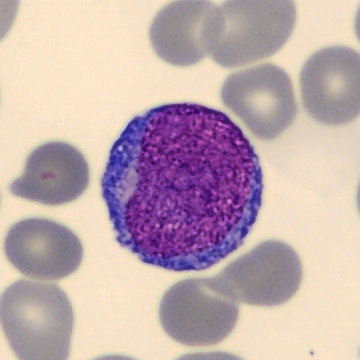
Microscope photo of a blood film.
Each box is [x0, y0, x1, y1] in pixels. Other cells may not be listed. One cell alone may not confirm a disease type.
Undifferentiated blast: [97, 98, 266, 274]